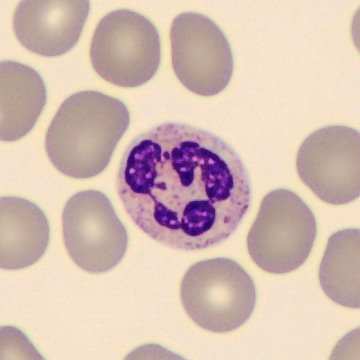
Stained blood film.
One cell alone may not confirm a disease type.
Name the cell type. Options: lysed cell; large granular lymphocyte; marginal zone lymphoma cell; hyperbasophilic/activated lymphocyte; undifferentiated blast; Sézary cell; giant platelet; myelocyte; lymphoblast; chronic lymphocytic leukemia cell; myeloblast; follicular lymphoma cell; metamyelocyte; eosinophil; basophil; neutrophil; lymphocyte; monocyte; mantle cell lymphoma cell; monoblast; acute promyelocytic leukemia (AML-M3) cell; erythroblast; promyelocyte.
The cell is a neutrophil.